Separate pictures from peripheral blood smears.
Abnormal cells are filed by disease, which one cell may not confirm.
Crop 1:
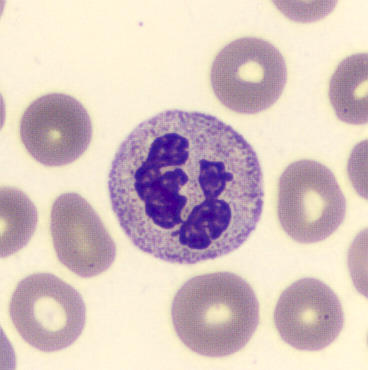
Neutrophil.
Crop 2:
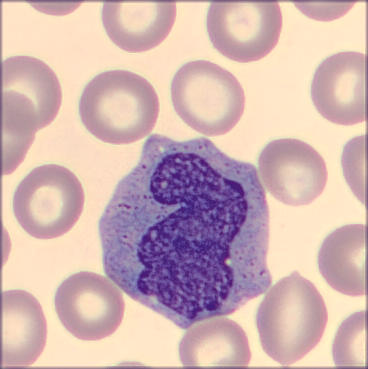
Monocyte.
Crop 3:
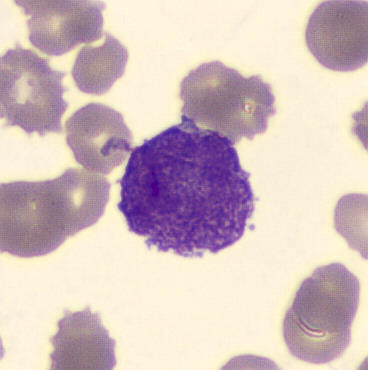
Acute promyelocytic leukemia (AML-M3) cell.
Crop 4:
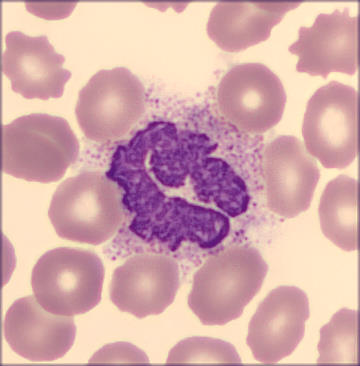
Lysed cell.